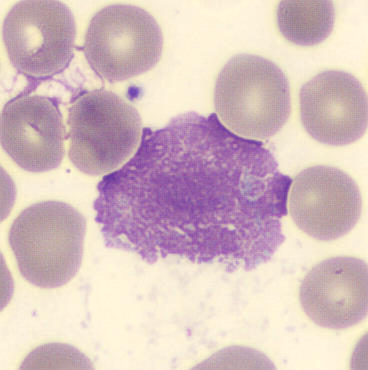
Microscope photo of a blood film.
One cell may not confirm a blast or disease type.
Classified as a lysed cell.